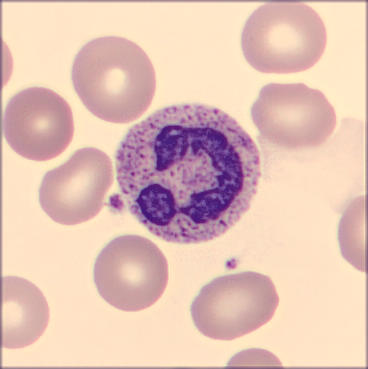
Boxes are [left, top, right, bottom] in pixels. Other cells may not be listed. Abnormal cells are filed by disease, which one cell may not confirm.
Microscope photo of a blood film.
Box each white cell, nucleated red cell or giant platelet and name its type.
Neutrophil: [113, 100, 261, 246]